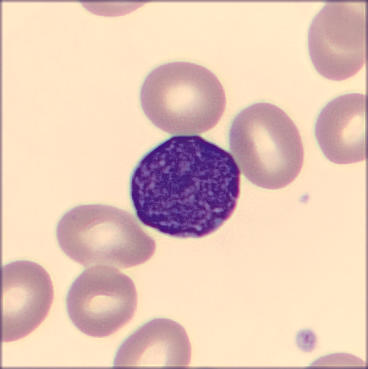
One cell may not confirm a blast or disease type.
Microscope photo of a blood film.
Lymphoblast.